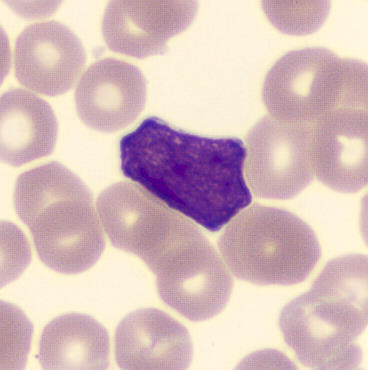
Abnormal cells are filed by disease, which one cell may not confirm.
Peripheral blood smear.
This is a follicular lymphoma cell.